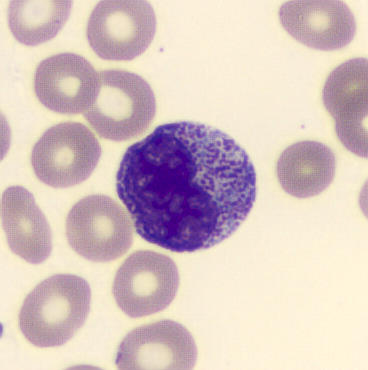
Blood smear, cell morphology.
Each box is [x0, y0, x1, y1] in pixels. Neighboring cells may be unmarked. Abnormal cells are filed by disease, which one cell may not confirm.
Metamyelocyte: [114, 117, 260, 258]